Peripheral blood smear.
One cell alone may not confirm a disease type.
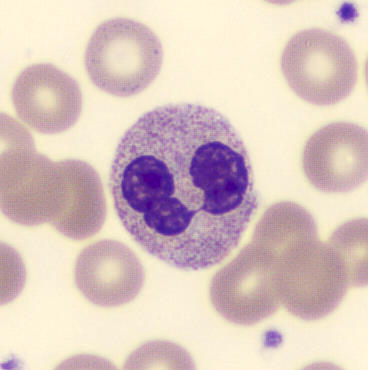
Neutrophil.